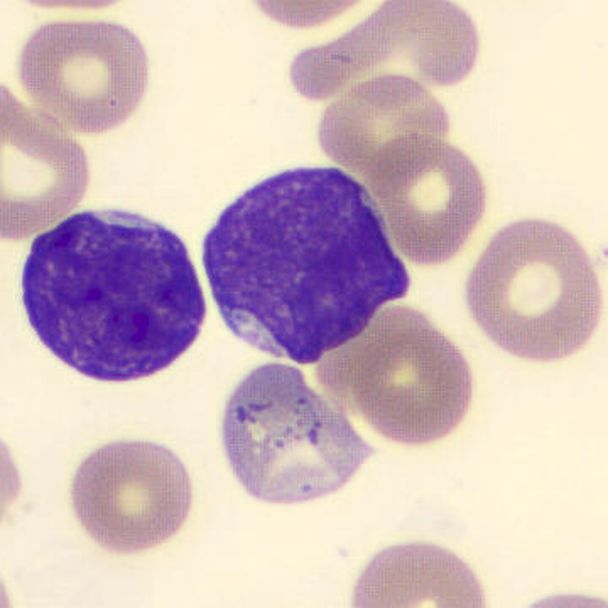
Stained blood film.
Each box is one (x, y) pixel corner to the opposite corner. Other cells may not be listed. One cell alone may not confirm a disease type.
Lysed cell: (17, 203) to (209, 384)
Undifferentiated blast: (202, 164) to (408, 364)